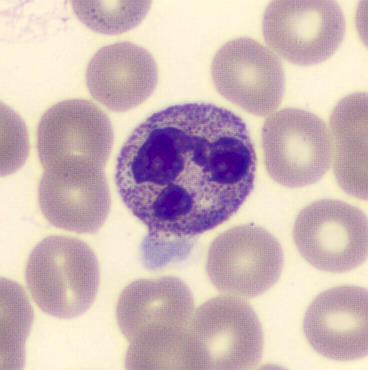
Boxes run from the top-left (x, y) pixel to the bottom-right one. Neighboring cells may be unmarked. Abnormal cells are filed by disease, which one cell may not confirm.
Peripheral blood smear.
Neutrophil: (114, 98) to (259, 267)